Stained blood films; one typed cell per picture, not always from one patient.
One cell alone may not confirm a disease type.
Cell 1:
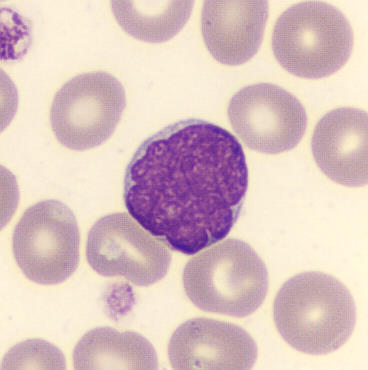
Mantle cell lymphoma cell.
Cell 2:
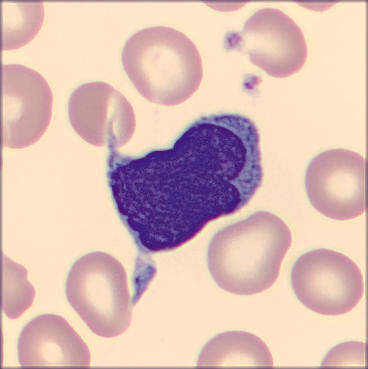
Sézary cell.
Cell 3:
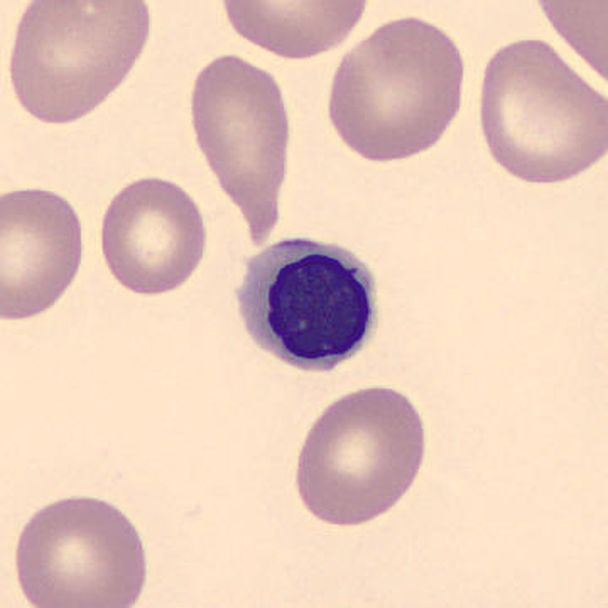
Erythroblast.
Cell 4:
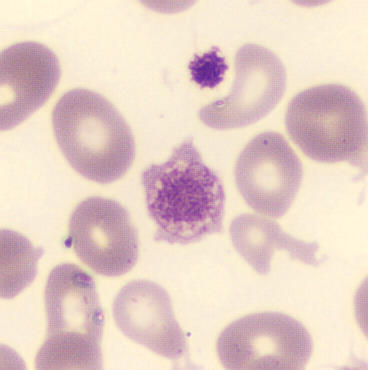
Giant platelet.